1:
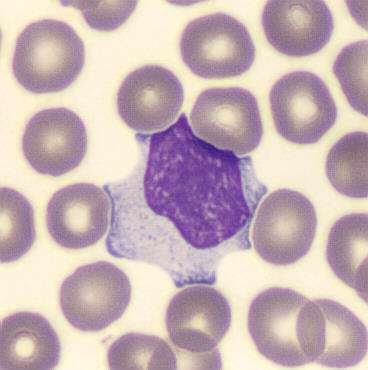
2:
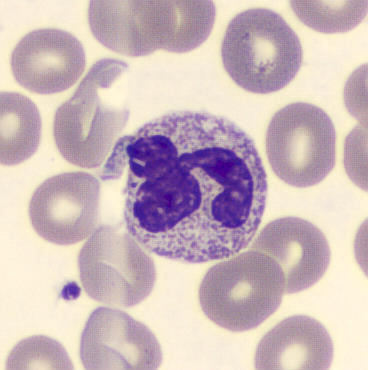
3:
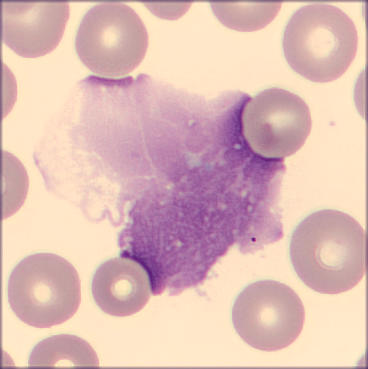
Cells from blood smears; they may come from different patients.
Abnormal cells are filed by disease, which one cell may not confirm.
1: large granular lymphocyte
2: neutrophil
3: lysed cell